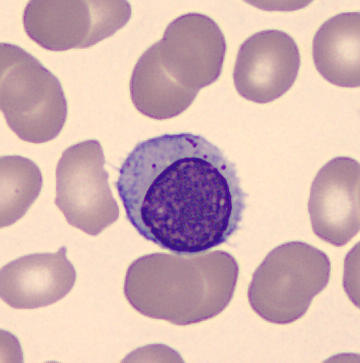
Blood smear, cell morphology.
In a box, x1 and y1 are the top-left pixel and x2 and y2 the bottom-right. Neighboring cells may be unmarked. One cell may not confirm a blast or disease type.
x1=115 y1=130 x2=245 y2=255: large granular lymphocyte